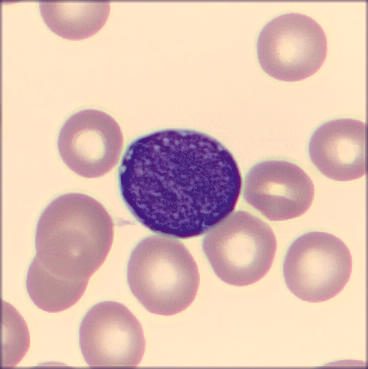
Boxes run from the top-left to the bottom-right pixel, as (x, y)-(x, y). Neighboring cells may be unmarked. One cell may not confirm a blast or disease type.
Microscope photo of a blood film.
Lymphoblast: (116, 124)-(241, 238)